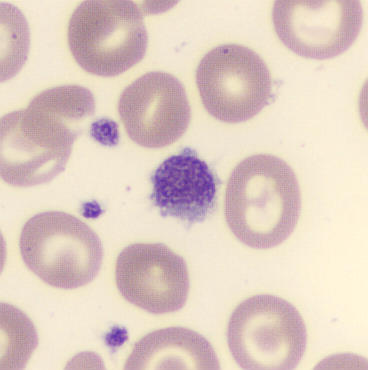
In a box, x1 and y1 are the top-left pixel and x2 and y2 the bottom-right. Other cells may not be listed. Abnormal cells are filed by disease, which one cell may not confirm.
Blood smear, cell morphology.
x1=146 y1=149 x2=220 y2=225: giant platelet